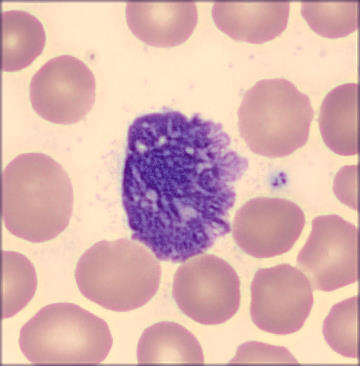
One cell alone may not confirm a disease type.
Blood smear, cell morphology.
Lysed cell.